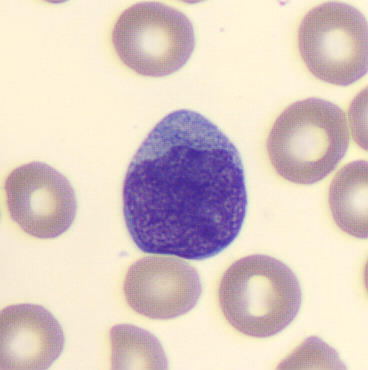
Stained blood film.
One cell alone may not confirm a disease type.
This is a myeloblast.